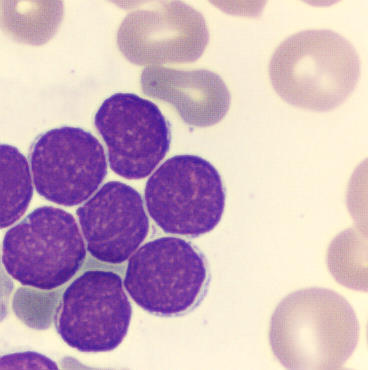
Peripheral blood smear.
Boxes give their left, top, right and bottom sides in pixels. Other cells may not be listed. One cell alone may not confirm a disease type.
7 cells are marked: follicular lymphoma cell (6) and erythroblast (1).
left=4, top=207, right=79, bottom=272: follicular lymphoma cell
left=27, top=122, right=107, bottom=205: follicular lymphoma cell
left=57, top=277, right=130, bottom=340: follicular lymphoma cell
left=86, top=186, right=142, bottom=263: erythroblast
left=93, top=92, right=171, bottom=178: follicular lymphoma cell
left=124, top=233, right=211, bottom=316: follicular lymphoma cell
left=143, top=153, right=227, bottom=237: follicular lymphoma cell